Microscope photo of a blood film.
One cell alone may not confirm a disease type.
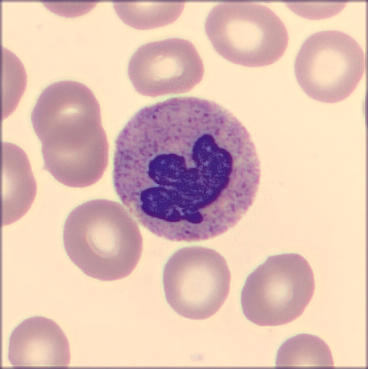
Neutrophil.